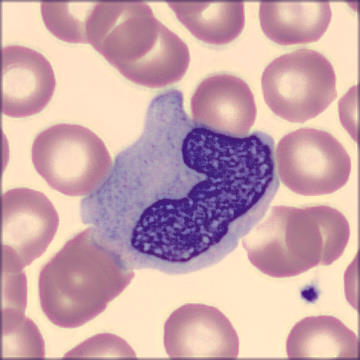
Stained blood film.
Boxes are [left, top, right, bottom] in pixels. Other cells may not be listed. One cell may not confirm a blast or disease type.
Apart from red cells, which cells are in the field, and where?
Monocyte: [82, 89, 277, 278]